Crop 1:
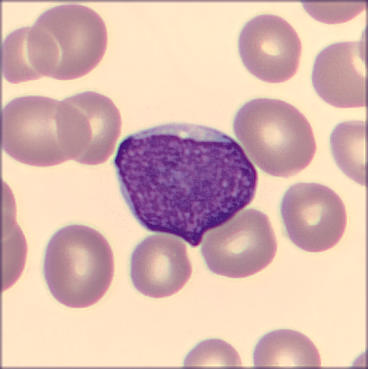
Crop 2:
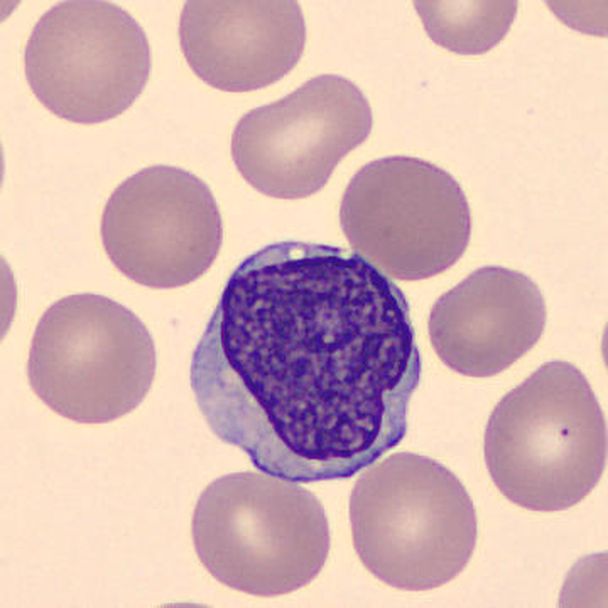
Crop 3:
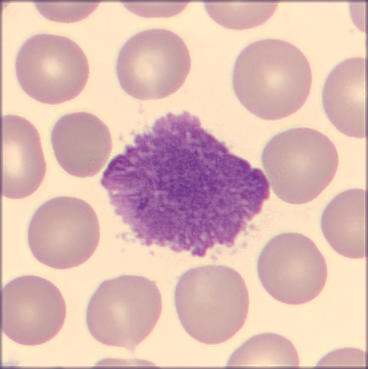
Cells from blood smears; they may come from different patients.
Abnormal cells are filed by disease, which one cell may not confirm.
Crop 1: lymphoblast
Crop 2: lymphocyte
Crop 3: lysed cell